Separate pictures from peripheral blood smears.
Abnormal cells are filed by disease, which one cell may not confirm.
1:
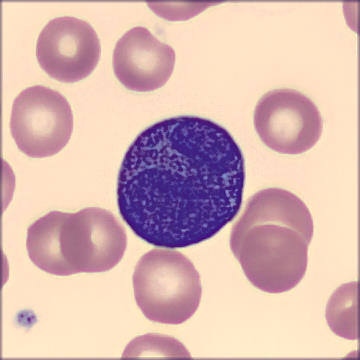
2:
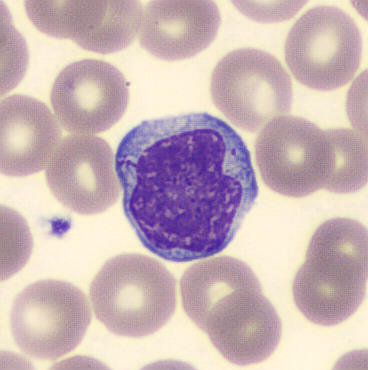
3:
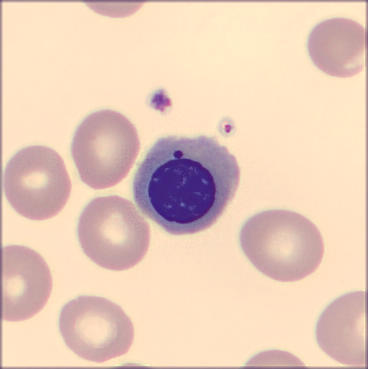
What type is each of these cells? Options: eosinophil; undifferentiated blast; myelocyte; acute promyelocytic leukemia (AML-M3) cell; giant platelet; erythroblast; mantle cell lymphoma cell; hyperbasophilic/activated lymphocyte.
1: acute promyelocytic leukemia (AML-M3) cell
2: hyperbasophilic/activated lymphocyte
3: erythroblast